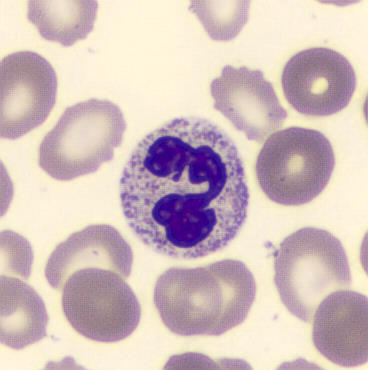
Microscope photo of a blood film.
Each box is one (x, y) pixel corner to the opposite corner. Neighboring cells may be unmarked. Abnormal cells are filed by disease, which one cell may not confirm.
Neutrophil: (116, 116) to (252, 262)